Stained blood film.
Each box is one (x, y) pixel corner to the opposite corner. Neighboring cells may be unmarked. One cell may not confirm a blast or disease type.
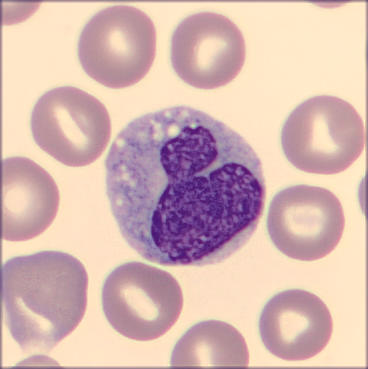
(103, 104) to (266, 268): monocyte